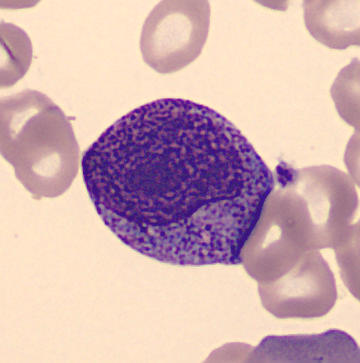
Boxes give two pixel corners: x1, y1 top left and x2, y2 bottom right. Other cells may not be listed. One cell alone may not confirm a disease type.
Blood smear, cell morphology.
Promyelocyte: x1=80 y1=93 x2=271 y2=270